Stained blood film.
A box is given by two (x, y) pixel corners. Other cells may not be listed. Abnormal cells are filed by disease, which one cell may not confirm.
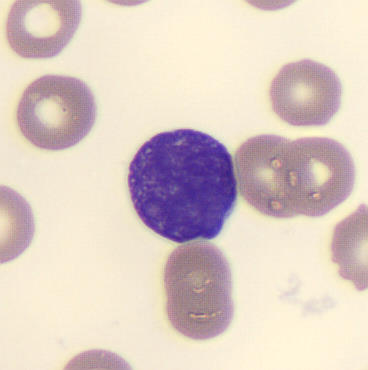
(126, 124)-(240, 243): lymphoblast